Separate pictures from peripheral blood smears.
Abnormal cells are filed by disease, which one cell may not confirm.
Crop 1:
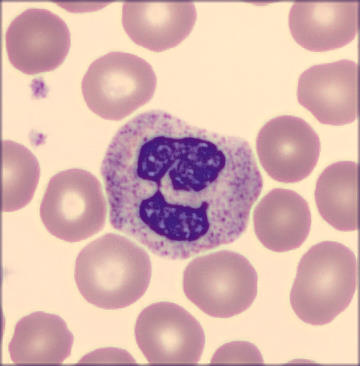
Neutrophil.
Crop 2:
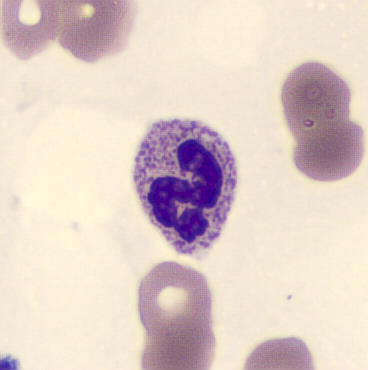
Neutrophil.
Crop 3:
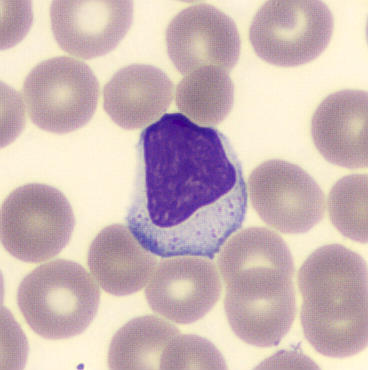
Large granular lymphocyte.
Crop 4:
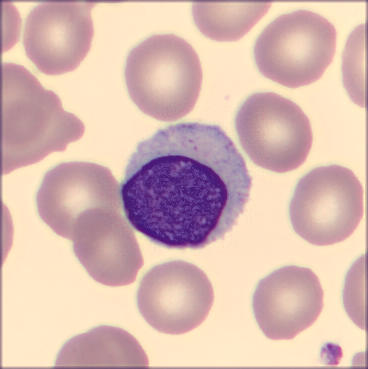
Large granular lymphocyte.
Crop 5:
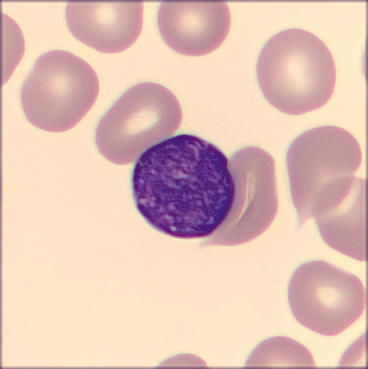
Lymphoblast.
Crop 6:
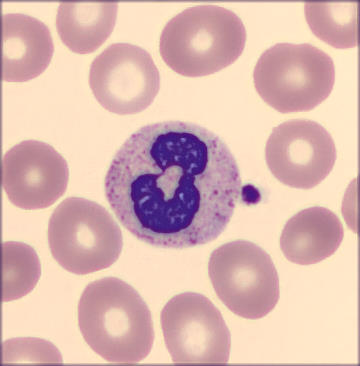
Neutrophil.